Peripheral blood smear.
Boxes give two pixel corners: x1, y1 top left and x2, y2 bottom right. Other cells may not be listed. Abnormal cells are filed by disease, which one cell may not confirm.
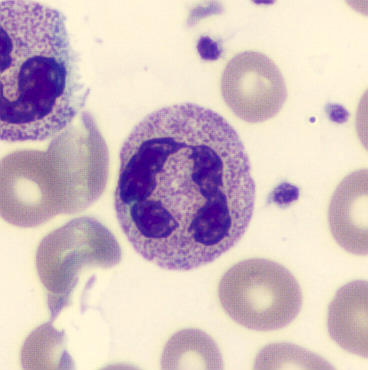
x1=112 y1=102 x2=258 y2=272: neutrophil